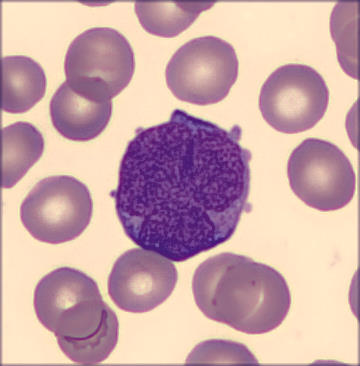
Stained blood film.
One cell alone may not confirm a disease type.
The cell is an acute promyelocytic leukemia (AML-M3) cell.